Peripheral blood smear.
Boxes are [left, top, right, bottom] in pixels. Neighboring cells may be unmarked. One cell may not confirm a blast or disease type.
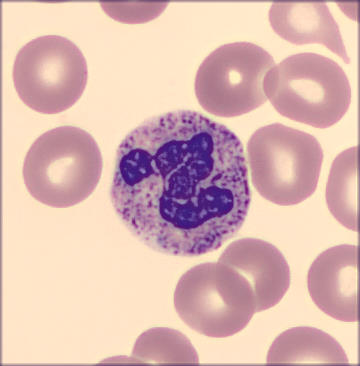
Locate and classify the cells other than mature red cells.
Neutrophil: [109, 106, 251, 256]